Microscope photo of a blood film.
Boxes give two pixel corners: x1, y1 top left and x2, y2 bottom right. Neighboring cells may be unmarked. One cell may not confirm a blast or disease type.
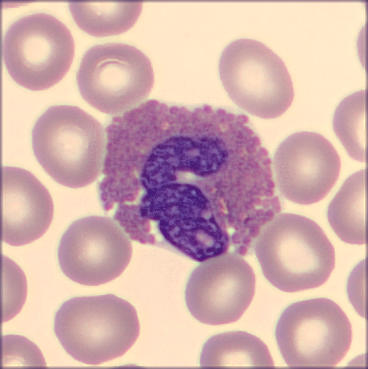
Eosinophil: x1=97 y1=98 x2=279 y2=264